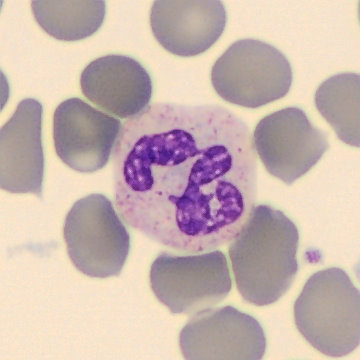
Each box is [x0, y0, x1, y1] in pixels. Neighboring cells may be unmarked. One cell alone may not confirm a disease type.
Blood smear, cell morphology.
Neutrophil: [111, 96, 257, 254]